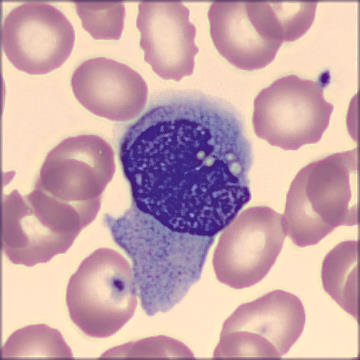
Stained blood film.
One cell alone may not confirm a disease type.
Monocyte.